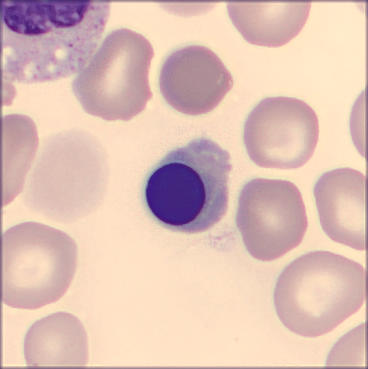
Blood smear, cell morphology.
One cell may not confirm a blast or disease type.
Erythroblast.